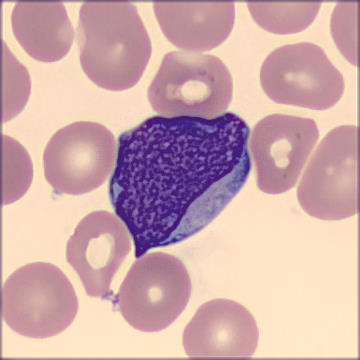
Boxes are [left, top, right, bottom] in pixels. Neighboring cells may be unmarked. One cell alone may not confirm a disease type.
Stained blood film.
Undifferentiated blast: [106, 110, 253, 256]